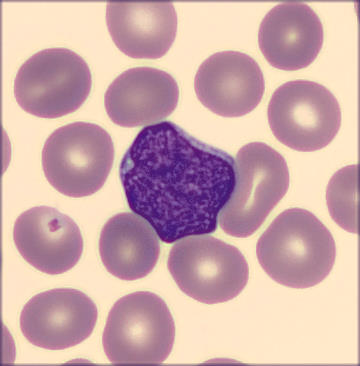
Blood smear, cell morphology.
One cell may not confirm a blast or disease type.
This is a follicular lymphoma cell.